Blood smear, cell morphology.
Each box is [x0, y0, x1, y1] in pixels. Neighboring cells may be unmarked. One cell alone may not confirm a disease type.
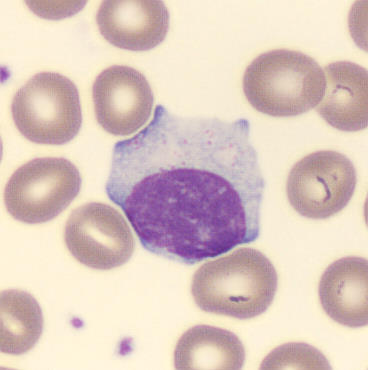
Large granular lymphocyte: [104, 105, 267, 267]